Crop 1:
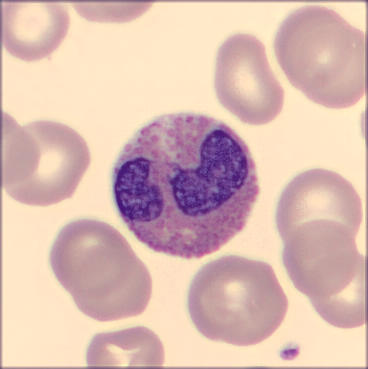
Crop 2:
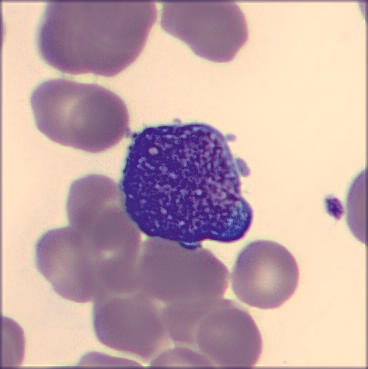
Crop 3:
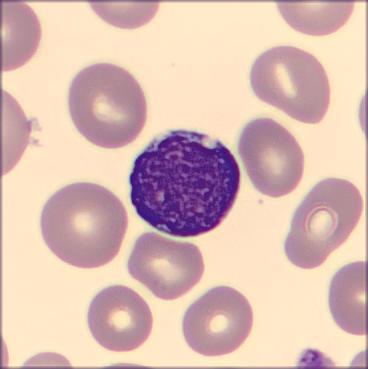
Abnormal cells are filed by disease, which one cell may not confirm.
Separate pictures from peripheral blood smears.
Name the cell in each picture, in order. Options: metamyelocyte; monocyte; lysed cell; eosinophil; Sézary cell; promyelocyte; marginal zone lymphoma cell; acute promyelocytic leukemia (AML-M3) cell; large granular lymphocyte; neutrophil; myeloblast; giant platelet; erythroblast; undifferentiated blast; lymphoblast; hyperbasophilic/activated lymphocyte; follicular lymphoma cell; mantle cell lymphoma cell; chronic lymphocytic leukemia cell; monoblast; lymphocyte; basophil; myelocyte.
Crop 1: eosinophil
Crop 2: lymphoblast
Crop 3: lymphoblast